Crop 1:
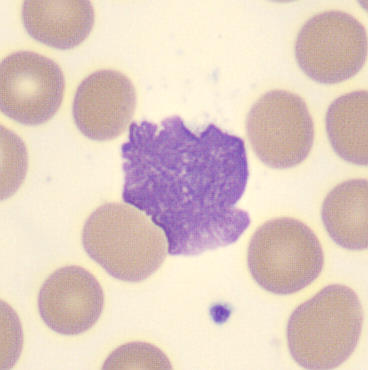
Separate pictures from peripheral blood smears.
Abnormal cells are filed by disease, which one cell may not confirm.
Lysed cell.
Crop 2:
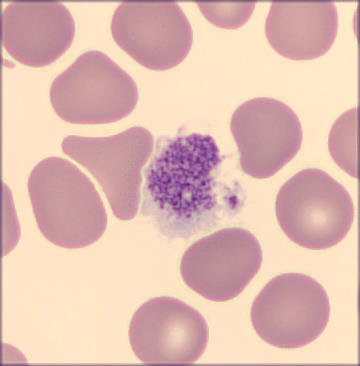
Giant platelet.